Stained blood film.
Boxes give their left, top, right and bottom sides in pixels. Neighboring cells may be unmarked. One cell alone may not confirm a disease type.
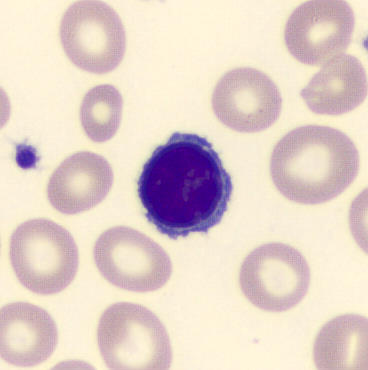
Lymphocyte: left=135, top=127, right=234, bottom=239